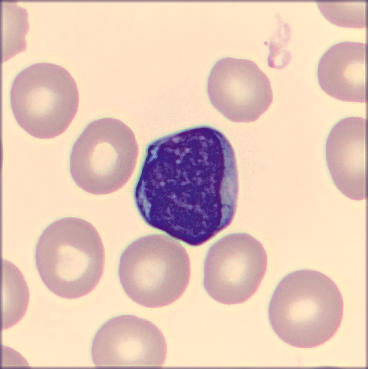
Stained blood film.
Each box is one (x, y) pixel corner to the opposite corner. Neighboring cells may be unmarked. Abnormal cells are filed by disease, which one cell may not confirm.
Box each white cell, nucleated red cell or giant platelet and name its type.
Chronic lymphocytic leukemia cell: (133, 122) to (240, 247)